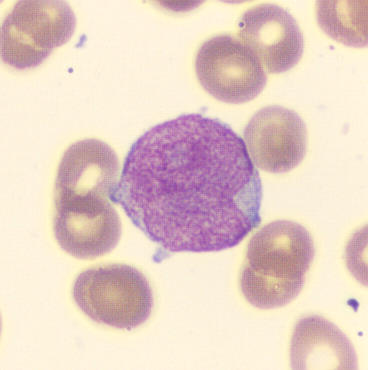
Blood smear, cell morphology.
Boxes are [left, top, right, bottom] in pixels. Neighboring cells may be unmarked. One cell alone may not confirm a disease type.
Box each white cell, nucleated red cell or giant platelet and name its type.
Acute promyelocytic leukemia (AML-M3) cell: [112, 110, 266, 258]